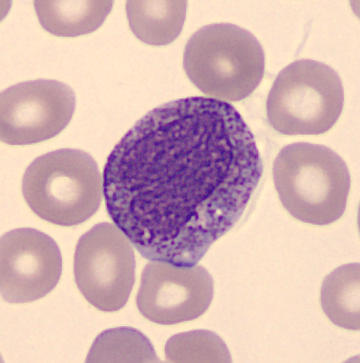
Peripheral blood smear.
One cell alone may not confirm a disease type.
Promyelocyte.